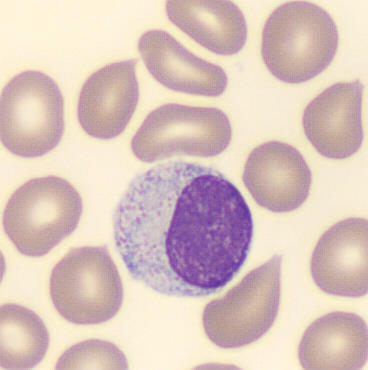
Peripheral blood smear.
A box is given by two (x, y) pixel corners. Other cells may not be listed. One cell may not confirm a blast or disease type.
(109, 158)-(256, 300): large granular lymphocyte